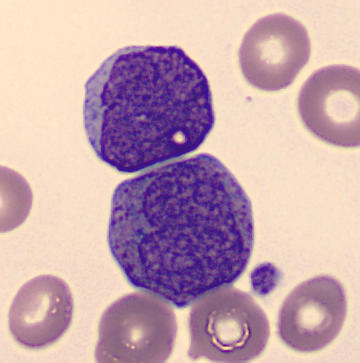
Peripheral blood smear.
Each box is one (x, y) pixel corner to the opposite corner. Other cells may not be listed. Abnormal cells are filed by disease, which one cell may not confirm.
(80, 41) to (217, 175): monoblast
(104, 153) to (255, 307): monoblast